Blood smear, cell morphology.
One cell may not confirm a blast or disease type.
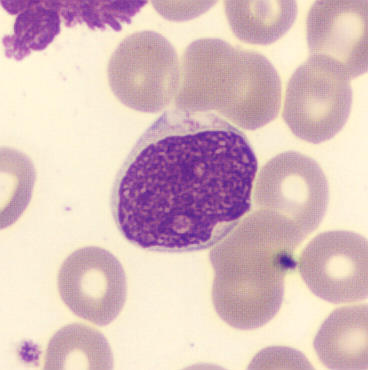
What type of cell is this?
The cell is a myeloblast.